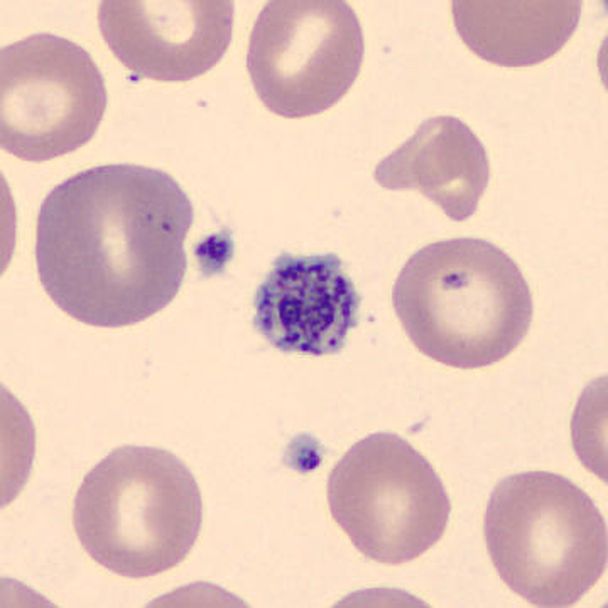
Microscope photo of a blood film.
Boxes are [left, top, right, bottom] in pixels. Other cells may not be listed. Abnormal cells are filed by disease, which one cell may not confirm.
Giant platelet: [252, 252, 360, 357]